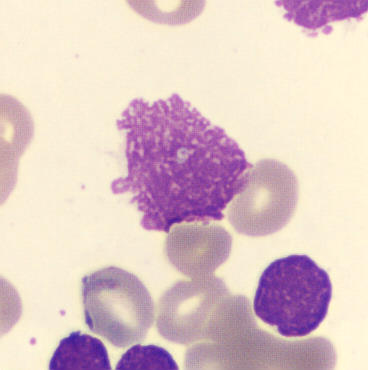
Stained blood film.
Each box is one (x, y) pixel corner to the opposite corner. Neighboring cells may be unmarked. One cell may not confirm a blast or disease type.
Lysed cell: (111, 90) to (250, 233)